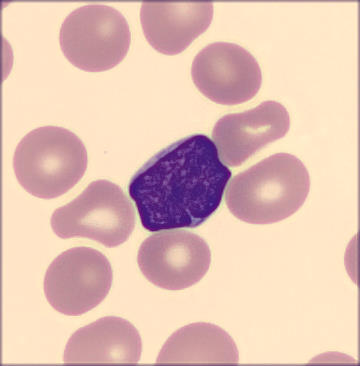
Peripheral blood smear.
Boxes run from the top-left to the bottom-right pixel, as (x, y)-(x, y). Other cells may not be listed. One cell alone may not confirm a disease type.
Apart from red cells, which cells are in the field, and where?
Follicular lymphoma cell: (127, 133)-(229, 232)